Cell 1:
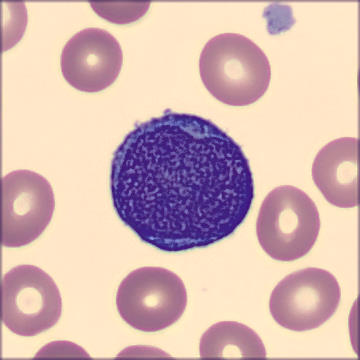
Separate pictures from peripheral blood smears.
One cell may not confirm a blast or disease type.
Acute promyelocytic leukemia (AML-M3) cell.
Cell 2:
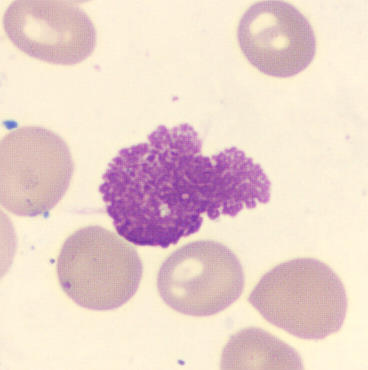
Lysed cell.
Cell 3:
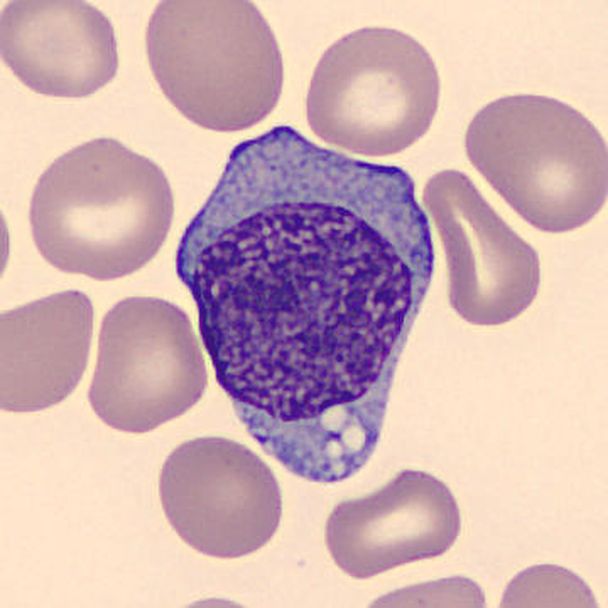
Monoblast.
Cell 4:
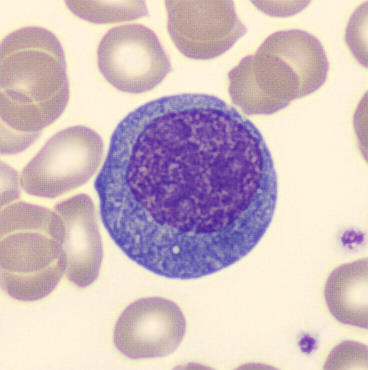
Hyperbasophilic/activated lymphocyte.